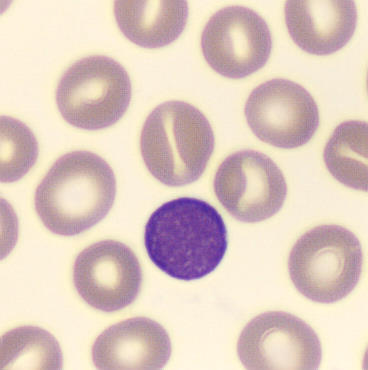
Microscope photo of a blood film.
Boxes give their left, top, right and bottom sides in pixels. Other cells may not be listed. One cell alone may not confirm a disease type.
Follicular lymphoma cell: left=142, top=192, right=229, bottom=281